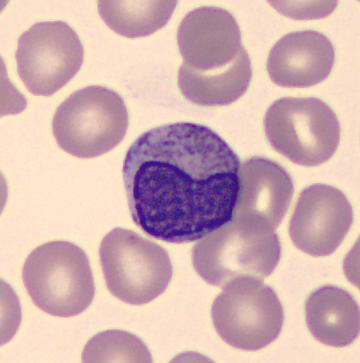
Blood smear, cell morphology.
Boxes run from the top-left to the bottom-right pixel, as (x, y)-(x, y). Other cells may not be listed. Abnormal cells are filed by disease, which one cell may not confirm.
(121, 120)-(243, 244): metamyelocyte